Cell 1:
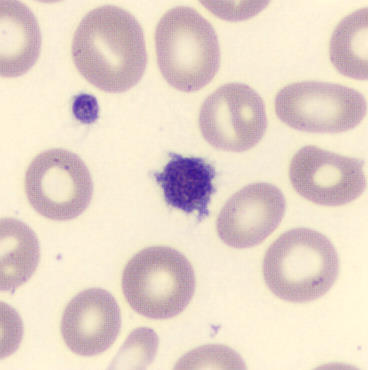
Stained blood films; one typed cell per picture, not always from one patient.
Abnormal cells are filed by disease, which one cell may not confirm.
Giant platelet.
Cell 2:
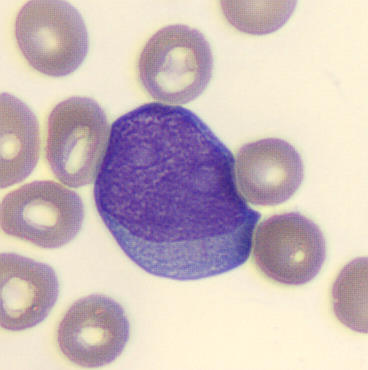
Myeloblast.
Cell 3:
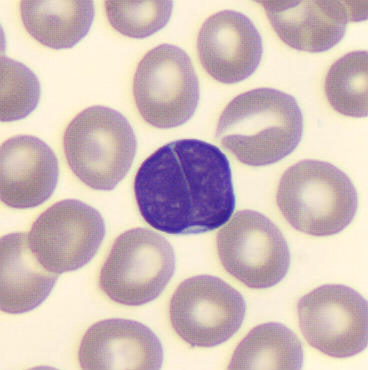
Follicular lymphoma cell.